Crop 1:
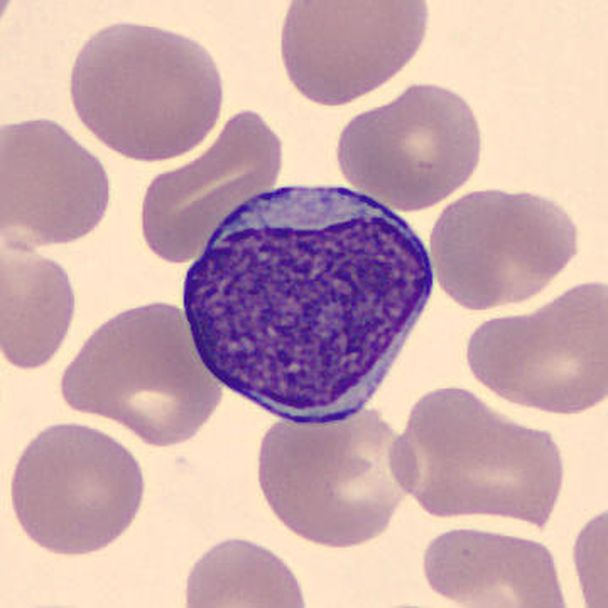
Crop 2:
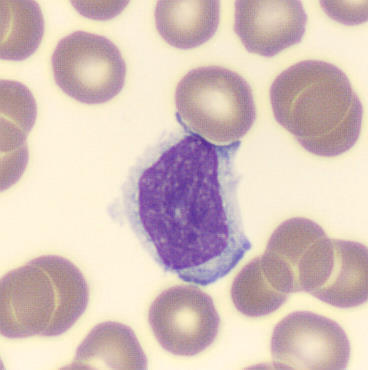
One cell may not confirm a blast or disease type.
Stained blood films; one typed cell per picture, not always from one patient.
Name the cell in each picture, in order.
Crop 1: hyperbasophilic/activated lymphocyte
Crop 2: hyperbasophilic/activated lymphocyte